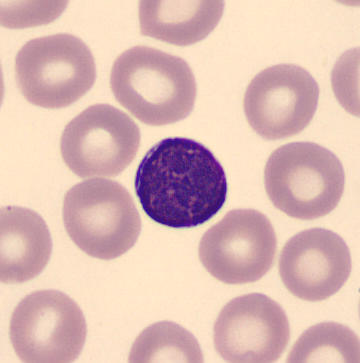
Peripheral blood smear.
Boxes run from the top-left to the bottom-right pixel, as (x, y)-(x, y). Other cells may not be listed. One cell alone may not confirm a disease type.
Chronic lymphocytic leukemia cell: (133, 133)-(229, 230)